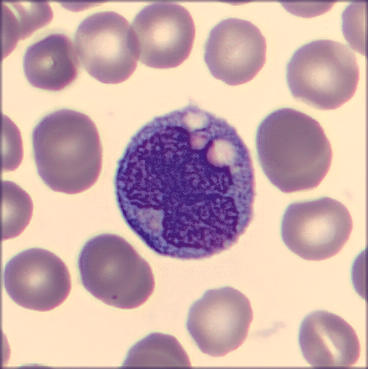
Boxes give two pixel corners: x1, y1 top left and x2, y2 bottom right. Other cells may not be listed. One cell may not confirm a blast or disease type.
Microscope photo of a blood film.
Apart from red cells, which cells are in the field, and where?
Monocyte: x1=111 y1=104 x2=257 y2=260